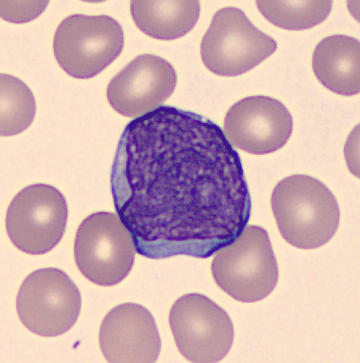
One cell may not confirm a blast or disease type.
Blood smear, cell morphology.
Lymphoblast.